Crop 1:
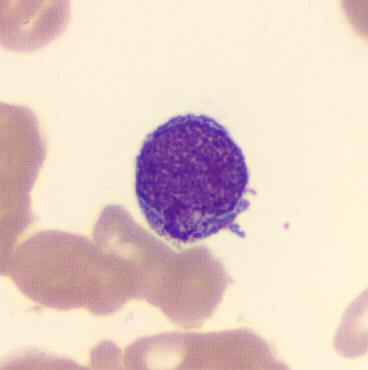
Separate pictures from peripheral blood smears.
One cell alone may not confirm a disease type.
Acute promyelocytic leukemia (AML-M3) cell.
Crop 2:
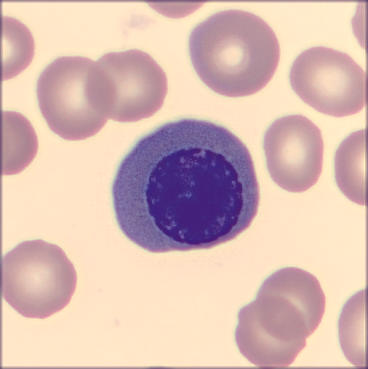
Erythroblast.